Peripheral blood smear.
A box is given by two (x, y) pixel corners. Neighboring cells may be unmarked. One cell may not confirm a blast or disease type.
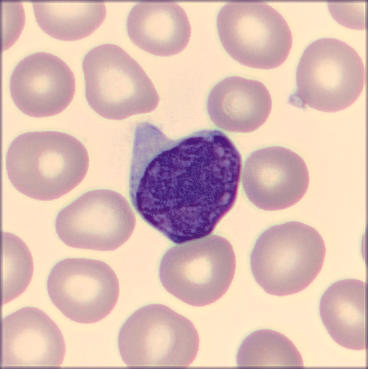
(128, 125)-(242, 243): Sézary cell